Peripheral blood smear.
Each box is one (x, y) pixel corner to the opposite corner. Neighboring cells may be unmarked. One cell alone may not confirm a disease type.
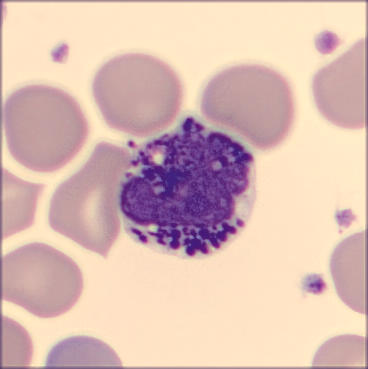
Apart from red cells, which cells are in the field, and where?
Basophil: (116, 115) to (258, 261)